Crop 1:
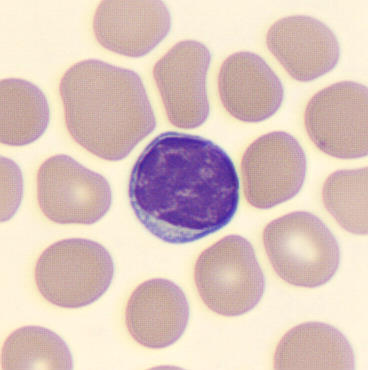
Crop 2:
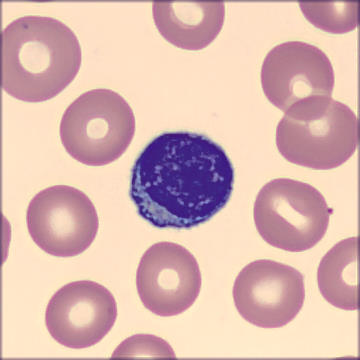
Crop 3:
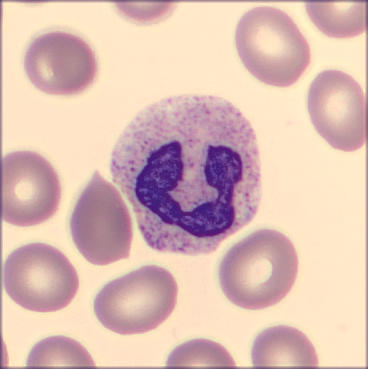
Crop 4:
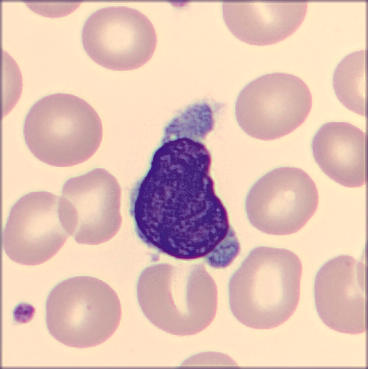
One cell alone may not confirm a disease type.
Cells from blood smears; they may come from different patients.
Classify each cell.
Crop 1: chronic lymphocytic leukemia cell
Crop 2: chronic lymphocytic leukemia cell
Crop 3: neutrophil
Crop 4: Sézary cell